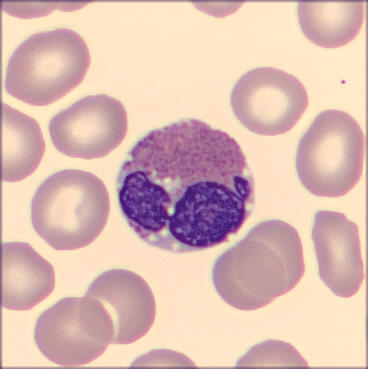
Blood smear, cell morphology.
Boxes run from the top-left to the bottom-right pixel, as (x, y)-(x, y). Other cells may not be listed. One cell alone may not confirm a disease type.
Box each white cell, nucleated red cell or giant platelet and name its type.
Eosinophil: (113, 117)-(255, 257)